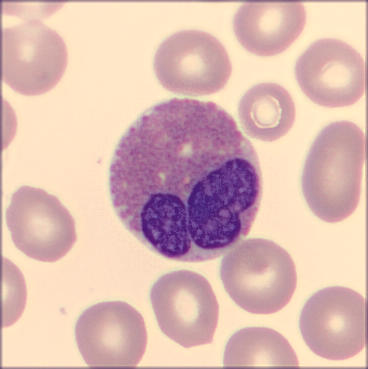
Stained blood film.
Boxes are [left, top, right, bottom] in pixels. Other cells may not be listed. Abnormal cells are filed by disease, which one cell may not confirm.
[105, 97, 263, 262]: eosinophil